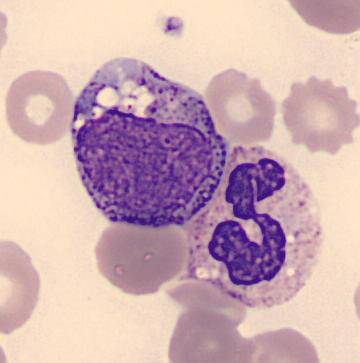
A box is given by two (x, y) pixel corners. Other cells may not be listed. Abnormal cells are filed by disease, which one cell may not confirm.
Stained blood film.
Monocyte: (68, 57)-(228, 230)